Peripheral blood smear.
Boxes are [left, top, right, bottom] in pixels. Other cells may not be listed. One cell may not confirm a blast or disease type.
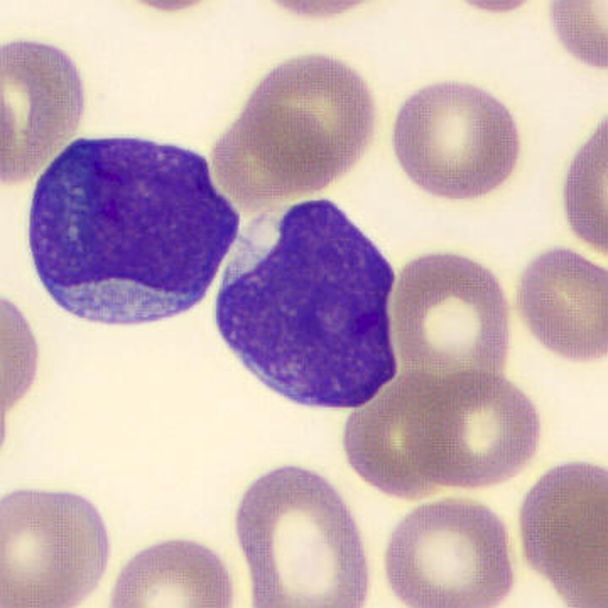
Undifferentiated blast: [24, 130, 240, 332]
Undifferentiated blast: [209, 196, 397, 413]